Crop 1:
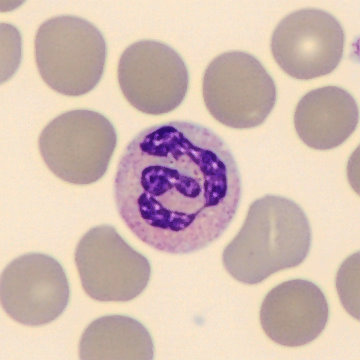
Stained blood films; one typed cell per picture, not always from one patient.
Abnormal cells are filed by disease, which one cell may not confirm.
Neutrophil.
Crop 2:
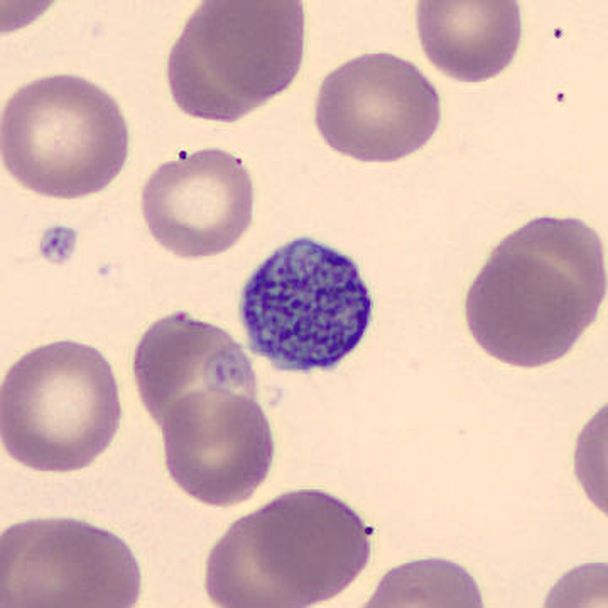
Giant platelet.
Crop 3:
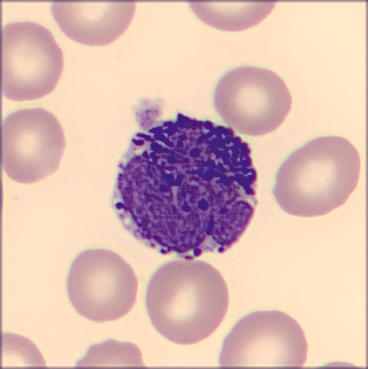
Basophil.
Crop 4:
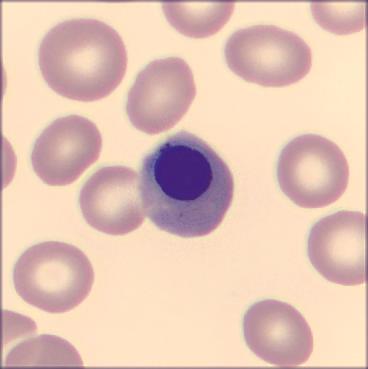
Erythroblast.